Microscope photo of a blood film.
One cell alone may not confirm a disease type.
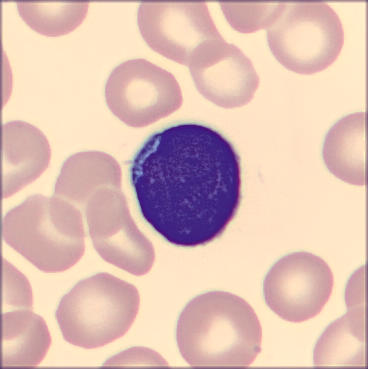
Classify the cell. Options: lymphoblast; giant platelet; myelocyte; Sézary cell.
This is a Sézary cell.